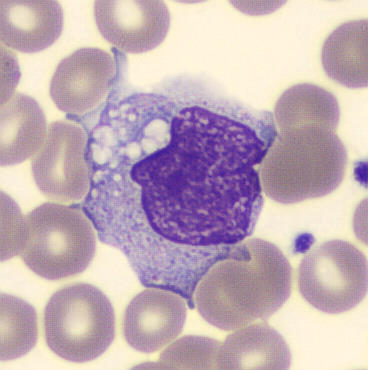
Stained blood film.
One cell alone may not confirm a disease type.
Classified as a monocyte.